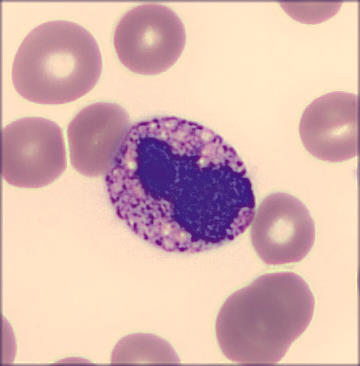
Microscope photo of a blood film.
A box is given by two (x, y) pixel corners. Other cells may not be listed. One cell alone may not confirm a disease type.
Basophil: (102, 113)-(255, 258)